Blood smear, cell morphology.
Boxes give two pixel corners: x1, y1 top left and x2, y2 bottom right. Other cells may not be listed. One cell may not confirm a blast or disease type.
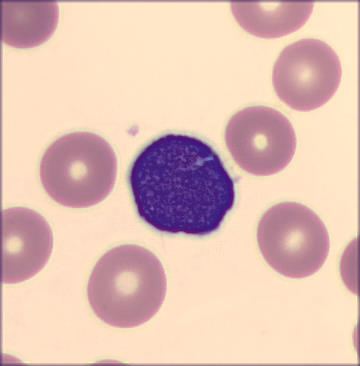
Lymphoblast: x1=126 y1=131 x2=236 y2=237